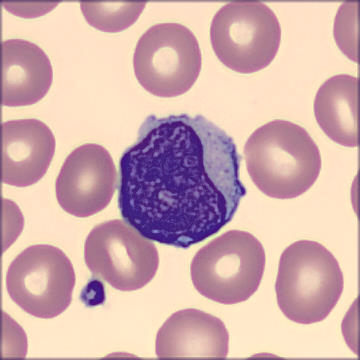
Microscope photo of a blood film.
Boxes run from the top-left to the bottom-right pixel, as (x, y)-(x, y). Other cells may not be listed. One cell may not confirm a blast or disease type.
Chronic lymphocytic leukemia cell: (116, 111)-(246, 250)